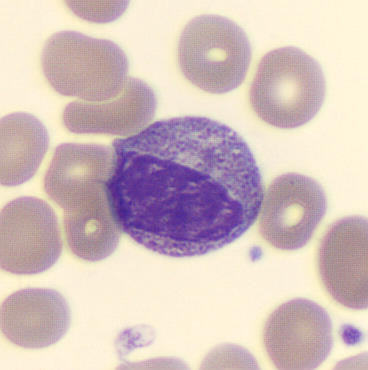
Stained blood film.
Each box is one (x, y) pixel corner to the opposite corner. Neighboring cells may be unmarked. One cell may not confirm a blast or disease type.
Myelocyte: (103, 113) to (268, 261)